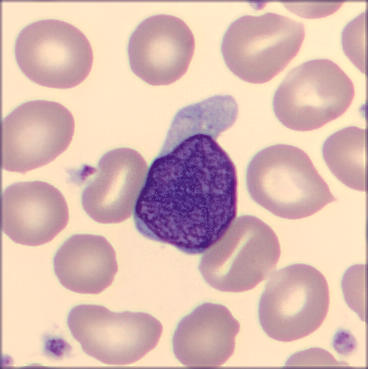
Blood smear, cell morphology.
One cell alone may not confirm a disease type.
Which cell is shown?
Sézary cell.